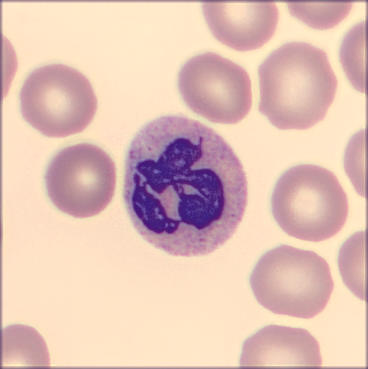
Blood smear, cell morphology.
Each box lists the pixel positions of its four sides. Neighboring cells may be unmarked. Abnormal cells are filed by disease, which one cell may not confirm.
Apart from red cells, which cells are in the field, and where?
Neutrophil: left=121, top=115, right=248, bottom=258